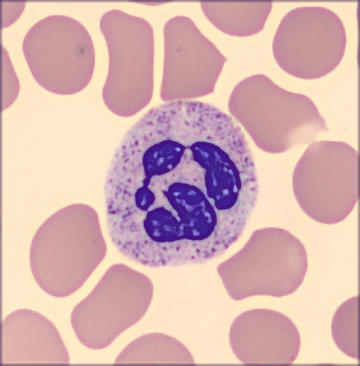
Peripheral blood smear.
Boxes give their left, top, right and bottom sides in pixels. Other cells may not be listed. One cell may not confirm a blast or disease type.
Neutrophil: left=101, top=99, right=259, bottom=269